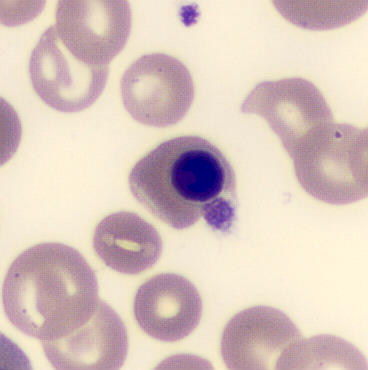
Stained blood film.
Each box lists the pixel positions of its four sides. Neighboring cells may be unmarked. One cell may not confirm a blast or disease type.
Erythroblast: left=128, top=134, right=238, bottom=228